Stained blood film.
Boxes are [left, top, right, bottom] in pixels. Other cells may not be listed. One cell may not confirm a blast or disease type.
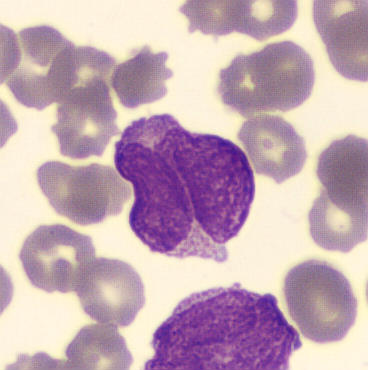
[114, 114, 258, 264]: acute promyelocytic leukemia (AML-M3) cell
[120, 282, 282, 370]: acute promyelocytic leukemia (AML-M3) cell